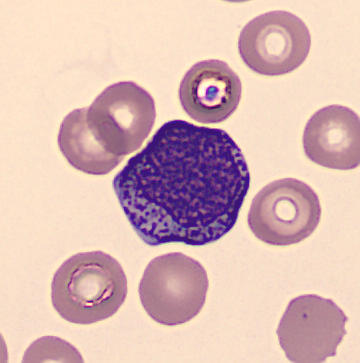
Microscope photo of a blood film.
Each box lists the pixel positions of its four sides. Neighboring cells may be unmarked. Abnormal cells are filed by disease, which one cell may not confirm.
left=113, top=118, right=252, bottom=249: myelocyte